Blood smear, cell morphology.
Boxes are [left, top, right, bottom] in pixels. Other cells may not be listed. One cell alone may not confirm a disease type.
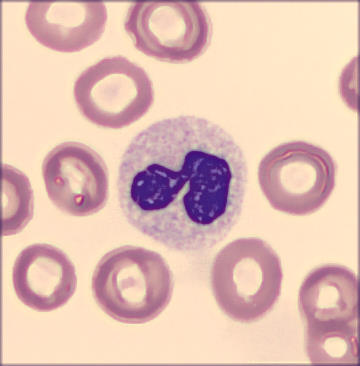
Neutrophil: [116, 114, 249, 255]